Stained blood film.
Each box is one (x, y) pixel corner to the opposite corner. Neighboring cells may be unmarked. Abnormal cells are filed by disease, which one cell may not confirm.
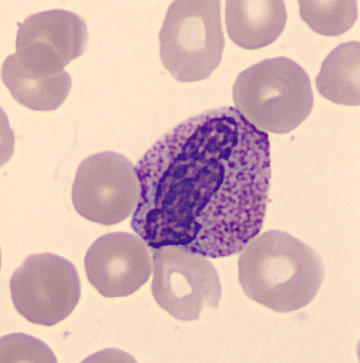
Metamyelocyte: (128, 105) to (272, 260)